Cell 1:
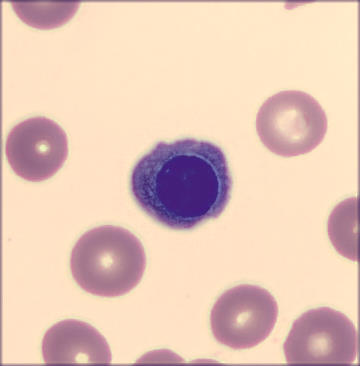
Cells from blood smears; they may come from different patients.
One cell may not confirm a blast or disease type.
Erythroblast.
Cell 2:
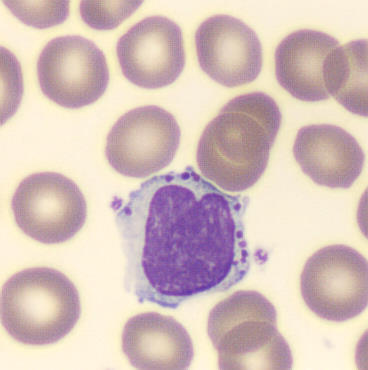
Large granular lymphocyte.
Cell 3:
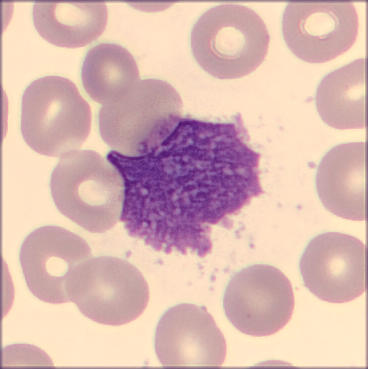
Lysed cell.
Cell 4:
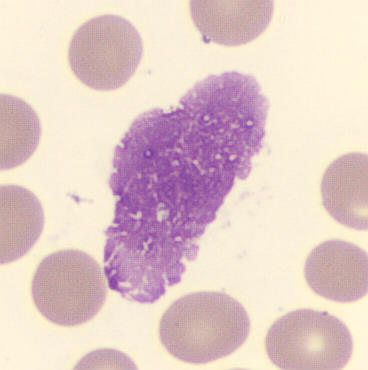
Lysed cell.
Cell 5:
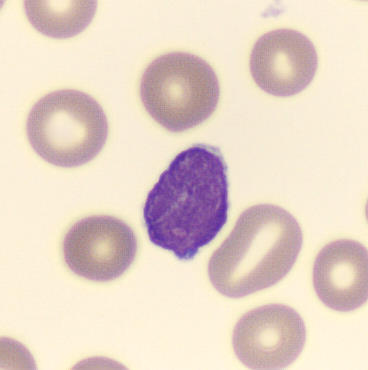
Follicular lymphoma cell.
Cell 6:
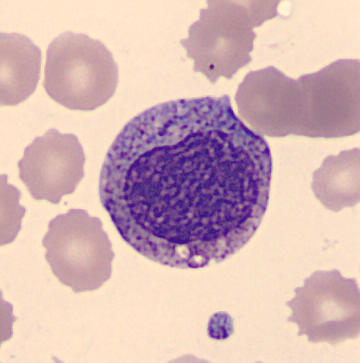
Promyelocyte.